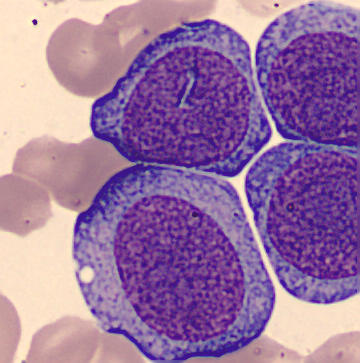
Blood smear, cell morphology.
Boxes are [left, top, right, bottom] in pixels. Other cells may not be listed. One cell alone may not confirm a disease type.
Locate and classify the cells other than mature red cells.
4 cells are marked: monoblast (4).
Monoblast: [73, 161, 271, 362]
Monoblast: [87, 16, 272, 181]
Monoblast: [242, 141, 360, 305]
Monoblast: [253, 0, 359, 146]